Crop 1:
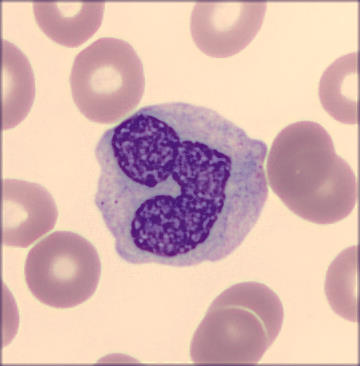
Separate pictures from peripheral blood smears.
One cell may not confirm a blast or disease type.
Monocyte.
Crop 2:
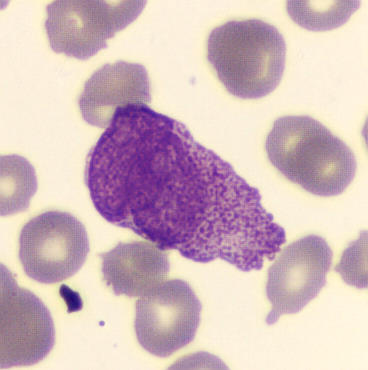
Acute promyelocytic leukemia (AML-M3) cell.
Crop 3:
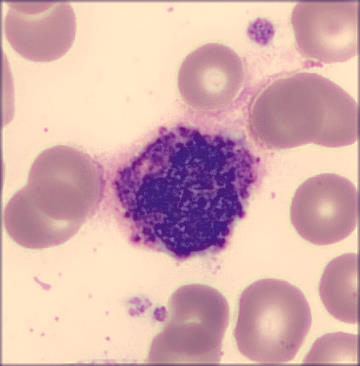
Basophil.
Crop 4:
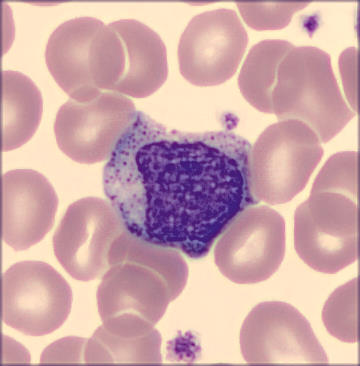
Myelocyte.